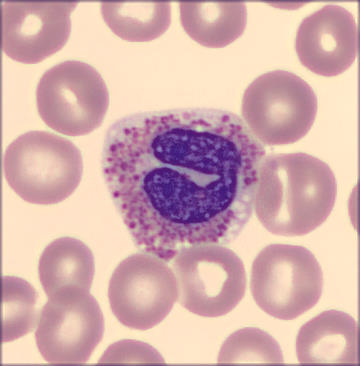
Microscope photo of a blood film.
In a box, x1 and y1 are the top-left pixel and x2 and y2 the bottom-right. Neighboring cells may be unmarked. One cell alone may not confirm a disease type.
Eosinophil: x1=101 y1=102 x2=263 y2=259